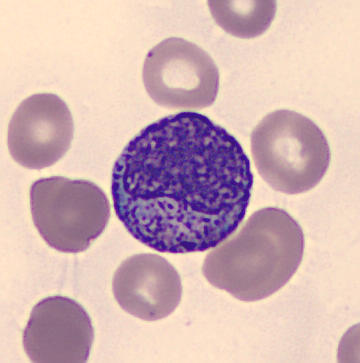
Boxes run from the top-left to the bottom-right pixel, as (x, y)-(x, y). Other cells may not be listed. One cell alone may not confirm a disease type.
Microscope photo of a blood film.
Promyelocyte: (109, 109)-(254, 255)